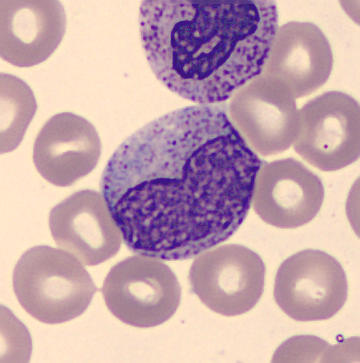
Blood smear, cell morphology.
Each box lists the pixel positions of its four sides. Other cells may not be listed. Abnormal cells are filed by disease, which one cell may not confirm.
left=100, top=105, right=261, bottom=261: metamyelocyte